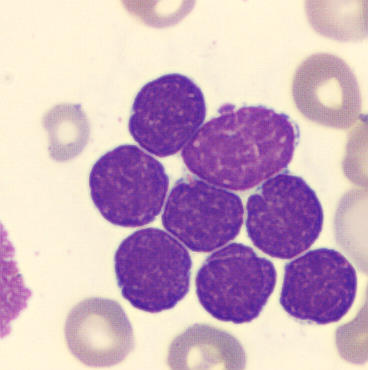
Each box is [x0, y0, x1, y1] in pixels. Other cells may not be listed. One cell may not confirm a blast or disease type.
Microscope photo of a blood film.
[86, 143, 167, 227]: follicular lymphoma cell
[113, 227, 189, 311]: follicular lymphoma cell
[126, 70, 207, 157]: follicular lymphoma cell
[161, 176, 242, 252]: follicular lymphoma cell
[188, 243, 275, 333]: follicular lymphoma cell
[241, 158, 321, 248]: follicular lymphoma cell
[275, 238, 357, 328]: follicular lymphoma cell
7 cells are marked: follicular lymphoma cell (7).